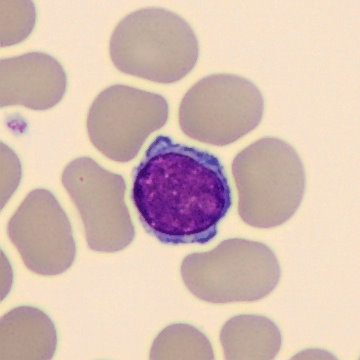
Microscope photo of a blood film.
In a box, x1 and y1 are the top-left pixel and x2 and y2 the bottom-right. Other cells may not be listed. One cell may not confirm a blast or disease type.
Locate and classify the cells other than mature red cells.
Chronic lymphocytic leukemia cell: x1=128 y1=133 x2=234 y2=248